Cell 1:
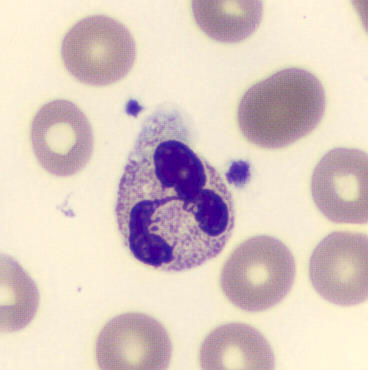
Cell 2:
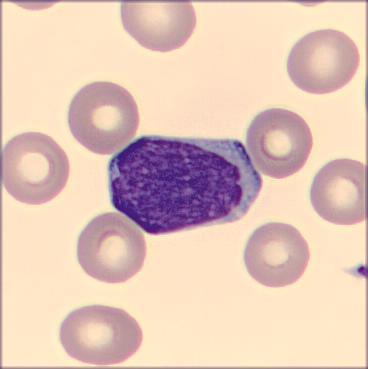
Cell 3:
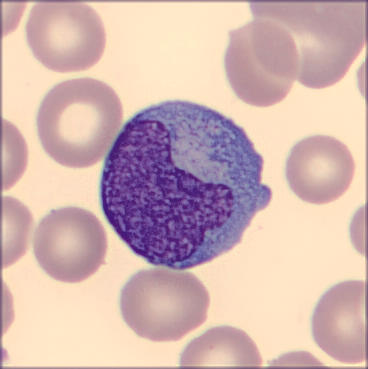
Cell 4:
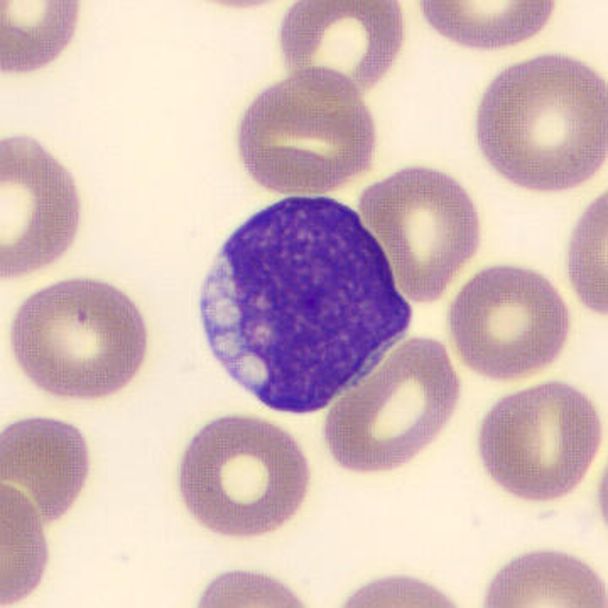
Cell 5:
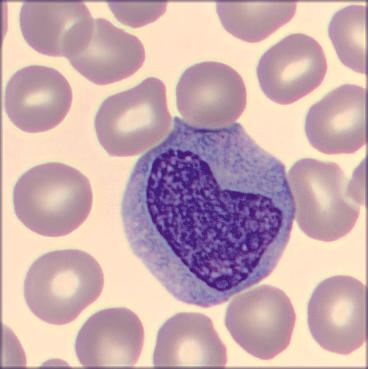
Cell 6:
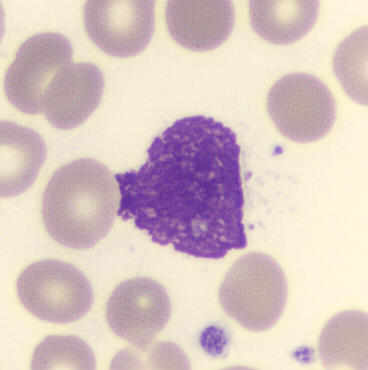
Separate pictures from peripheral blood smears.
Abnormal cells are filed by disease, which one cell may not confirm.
Cell 1: neutrophil
Cell 2: chronic lymphocytic leukemia cell
Cell 3: hyperbasophilic/activated lymphocyte
Cell 4: undifferentiated blast
Cell 5: monocyte
Cell 6: lysed cell